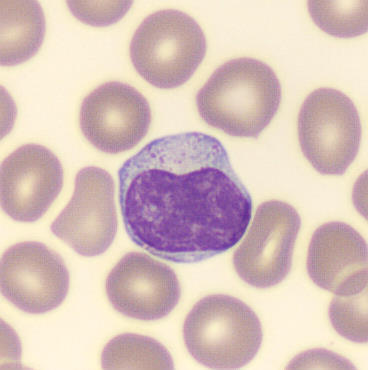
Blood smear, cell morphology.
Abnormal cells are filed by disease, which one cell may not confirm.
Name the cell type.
Large granular lymphocyte.